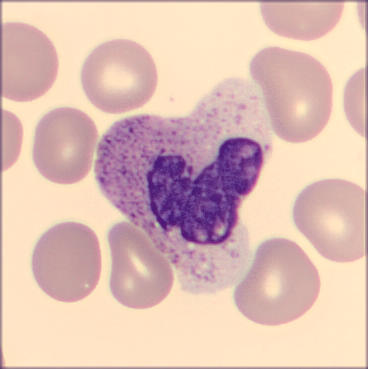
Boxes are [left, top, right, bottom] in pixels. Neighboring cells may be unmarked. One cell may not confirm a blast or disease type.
Blood smear, cell morphology.
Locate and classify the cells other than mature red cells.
Neutrophil: [93, 86, 266, 298]